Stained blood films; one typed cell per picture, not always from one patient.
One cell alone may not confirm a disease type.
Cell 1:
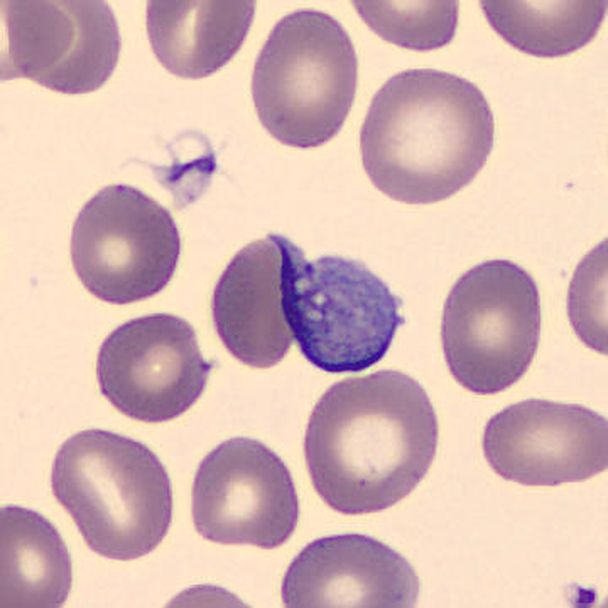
Giant platelet.
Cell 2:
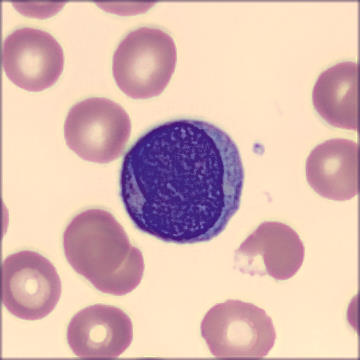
Acute promyelocytic leukemia (AML-M3) cell.